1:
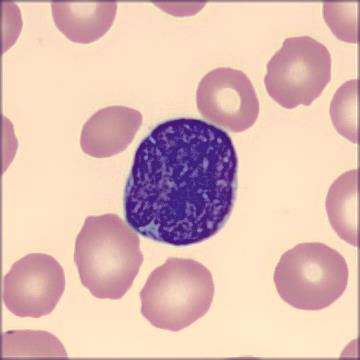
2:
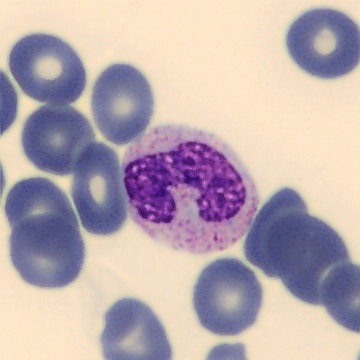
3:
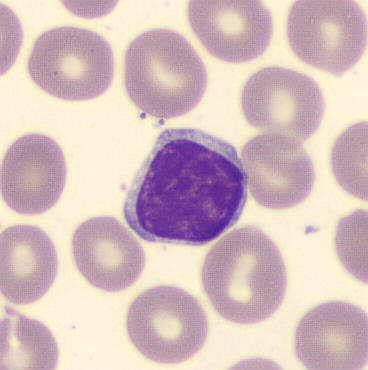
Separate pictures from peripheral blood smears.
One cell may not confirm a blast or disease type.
1: undifferentiated blast
2: neutrophil
3: chronic lymphocytic leukemia cell